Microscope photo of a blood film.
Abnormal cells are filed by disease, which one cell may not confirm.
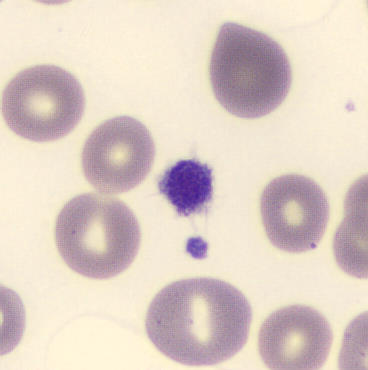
Classified as a giant platelet.